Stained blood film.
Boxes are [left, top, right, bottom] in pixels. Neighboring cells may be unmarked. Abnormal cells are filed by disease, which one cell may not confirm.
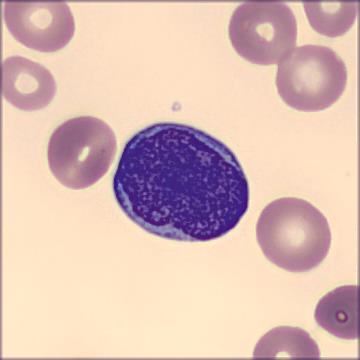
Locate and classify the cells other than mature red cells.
Undifferentiated blast: [112, 119, 251, 245]